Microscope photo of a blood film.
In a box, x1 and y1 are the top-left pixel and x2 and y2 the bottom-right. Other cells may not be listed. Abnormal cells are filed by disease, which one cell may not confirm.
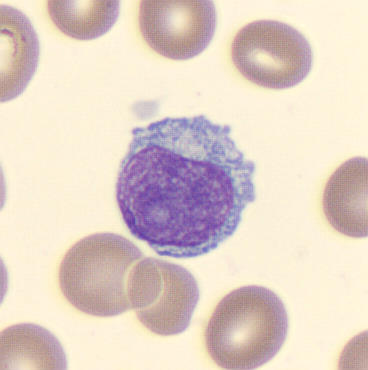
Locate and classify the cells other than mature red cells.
Chronic lymphocytic leukemia cell: x1=113 y1=111 x2=259 y2=261